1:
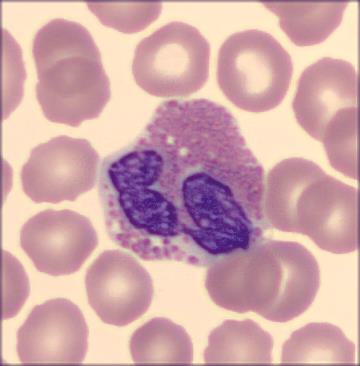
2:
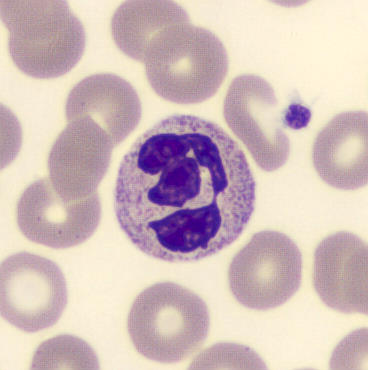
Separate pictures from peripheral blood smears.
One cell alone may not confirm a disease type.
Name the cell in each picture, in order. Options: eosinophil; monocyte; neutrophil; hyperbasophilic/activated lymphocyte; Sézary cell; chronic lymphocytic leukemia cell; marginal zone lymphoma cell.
1: eosinophil
2: neutrophil